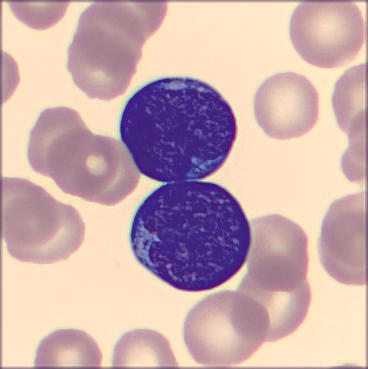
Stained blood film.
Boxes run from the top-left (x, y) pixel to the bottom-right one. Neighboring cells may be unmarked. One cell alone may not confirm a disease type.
Lymphoblast: (117, 71) to (238, 184)
Lymphoblast: (127, 177) to (251, 292)